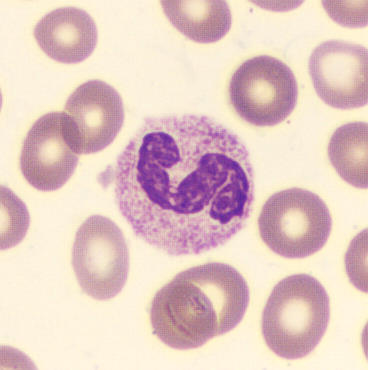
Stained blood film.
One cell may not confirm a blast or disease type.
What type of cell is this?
Neutrophil.